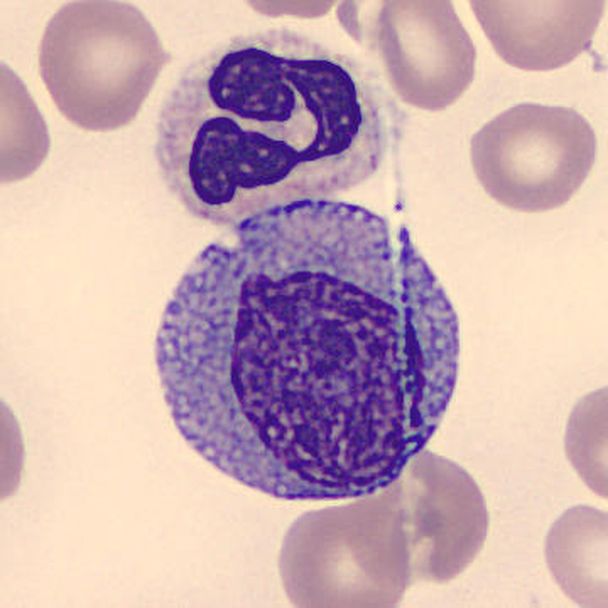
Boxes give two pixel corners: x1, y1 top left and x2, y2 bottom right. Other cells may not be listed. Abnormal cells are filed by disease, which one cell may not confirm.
Stained blood film.
Monoblast: x1=144 y1=228 x2=452 y2=496
Neutrophil: x1=152 y1=24 x2=380 y2=236